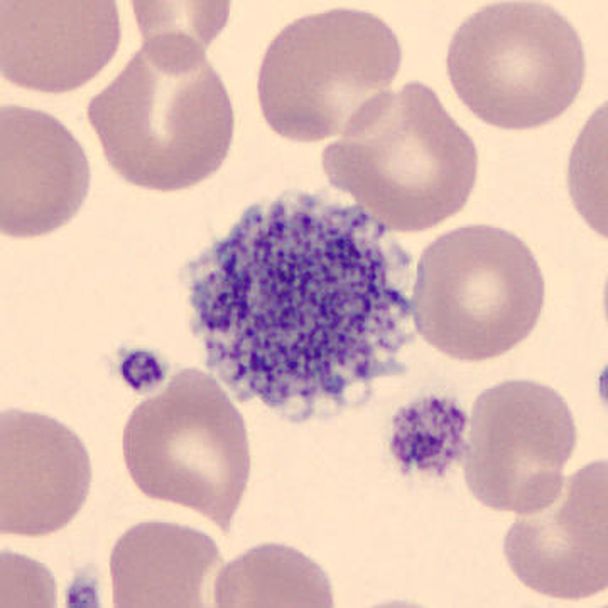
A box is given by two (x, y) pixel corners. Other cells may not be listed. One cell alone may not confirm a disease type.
Peripheral blood smear.
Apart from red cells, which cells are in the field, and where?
Giant platelet: (182, 191)-(409, 427)